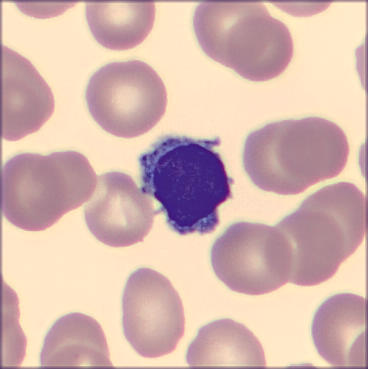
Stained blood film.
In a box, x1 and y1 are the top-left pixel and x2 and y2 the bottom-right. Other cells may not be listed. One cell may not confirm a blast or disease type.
Lymphocyte: x1=138 y1=132 x2=230 y2=235